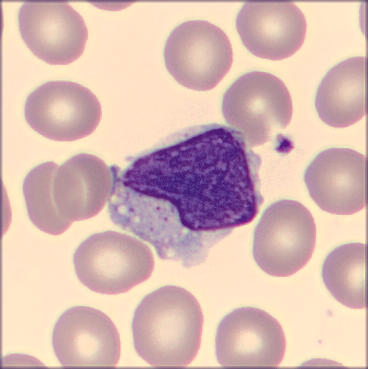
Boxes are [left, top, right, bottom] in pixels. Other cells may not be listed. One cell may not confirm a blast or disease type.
Blood smear, cell morphology.
[107, 121, 262, 266]: large granular lymphocyte